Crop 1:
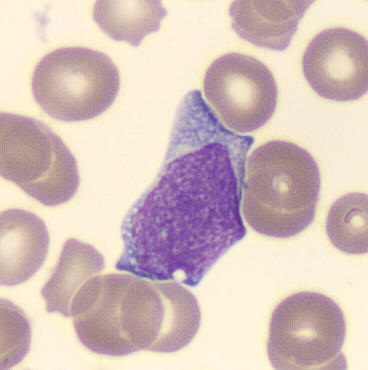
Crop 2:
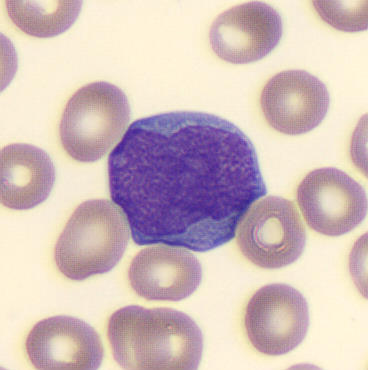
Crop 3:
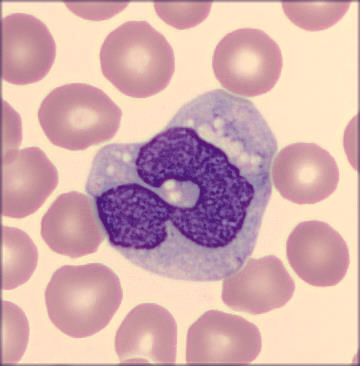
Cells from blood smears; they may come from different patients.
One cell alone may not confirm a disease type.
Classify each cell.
Crop 1: undifferentiated blast
Crop 2: myeloblast
Crop 3: monocyte